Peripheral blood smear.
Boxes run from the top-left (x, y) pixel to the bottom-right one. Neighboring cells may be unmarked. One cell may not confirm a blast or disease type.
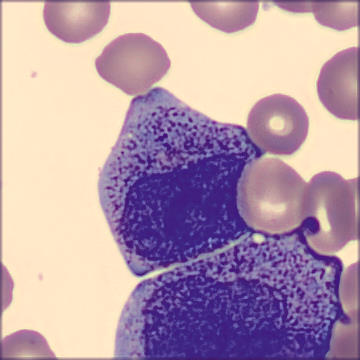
(95, 86) to (259, 281): acute promyelocytic leukemia (AML-M3) cell
(109, 239) to (343, 360): acute promyelocytic leukemia (AML-M3) cell